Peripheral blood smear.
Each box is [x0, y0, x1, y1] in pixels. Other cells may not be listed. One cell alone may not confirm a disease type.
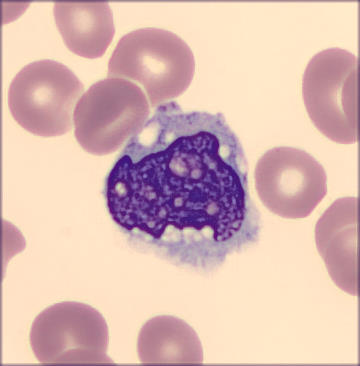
Monocyte: [101, 103, 258, 274]